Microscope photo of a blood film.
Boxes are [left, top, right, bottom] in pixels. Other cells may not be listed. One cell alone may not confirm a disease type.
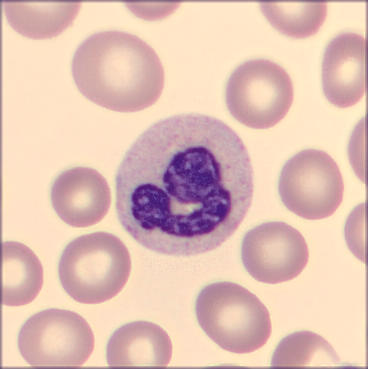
Neutrophil: [113, 113, 255, 259]